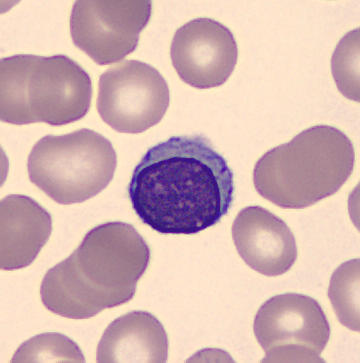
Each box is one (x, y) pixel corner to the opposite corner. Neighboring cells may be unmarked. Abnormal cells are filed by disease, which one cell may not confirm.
Stained blood film.
(127, 133) to (235, 236): large granular lymphocyte